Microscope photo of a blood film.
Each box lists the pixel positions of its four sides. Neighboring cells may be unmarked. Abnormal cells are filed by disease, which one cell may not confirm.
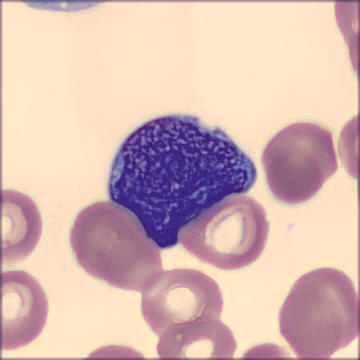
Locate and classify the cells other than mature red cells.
Undifferentiated blast: left=105, top=110, right=256, bottom=246